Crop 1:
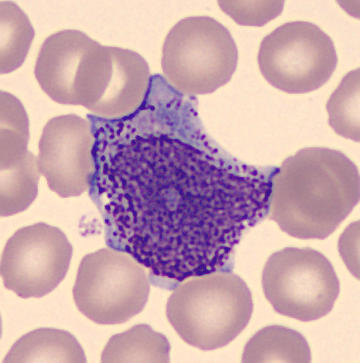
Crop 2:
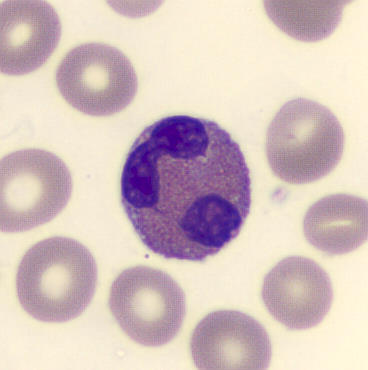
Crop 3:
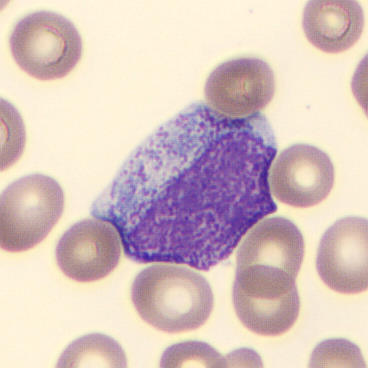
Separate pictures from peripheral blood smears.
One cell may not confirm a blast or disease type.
Crop 1: promyelocyte
Crop 2: eosinophil
Crop 3: promyelocyte